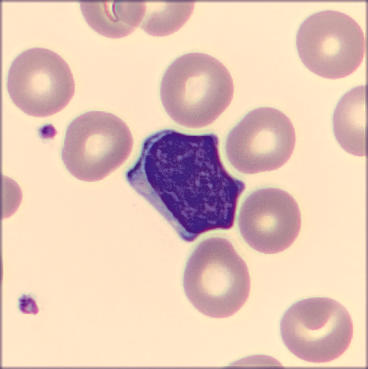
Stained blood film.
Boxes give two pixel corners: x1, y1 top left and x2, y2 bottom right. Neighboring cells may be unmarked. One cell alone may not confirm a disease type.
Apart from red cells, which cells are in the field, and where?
Chronic lymphocytic leukemia cell: x1=127 y1=127 x2=243 y2=241